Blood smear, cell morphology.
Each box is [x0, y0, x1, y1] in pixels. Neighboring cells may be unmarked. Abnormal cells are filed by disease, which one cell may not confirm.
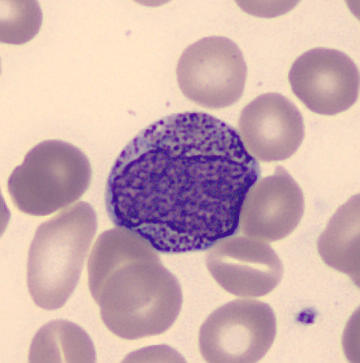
Promyelocyte: [104, 109, 260, 254]